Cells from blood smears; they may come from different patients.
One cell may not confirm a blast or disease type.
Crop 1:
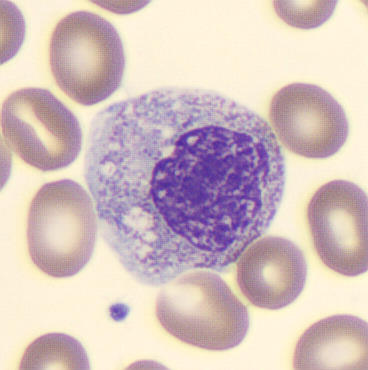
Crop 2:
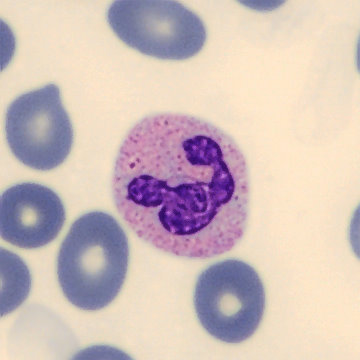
Crop 1: myelocyte
Crop 2: neutrophil